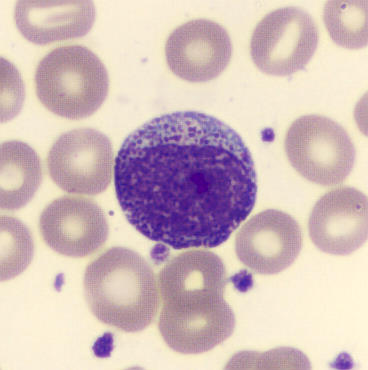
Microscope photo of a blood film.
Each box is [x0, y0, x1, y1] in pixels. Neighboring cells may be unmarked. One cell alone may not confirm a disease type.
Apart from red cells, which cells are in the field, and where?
Promyelocyte: [112, 107, 259, 250]